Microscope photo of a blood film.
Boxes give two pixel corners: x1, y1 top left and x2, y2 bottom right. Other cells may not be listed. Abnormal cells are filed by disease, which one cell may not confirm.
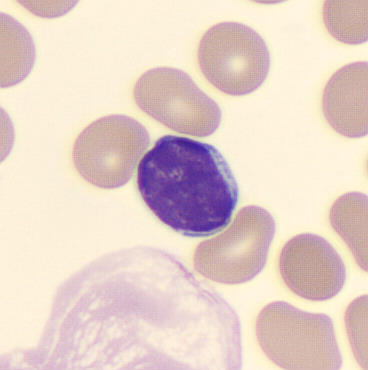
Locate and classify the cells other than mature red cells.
Chronic lymphocytic leukemia cell: x1=135 y1=131 x2=241 y2=239